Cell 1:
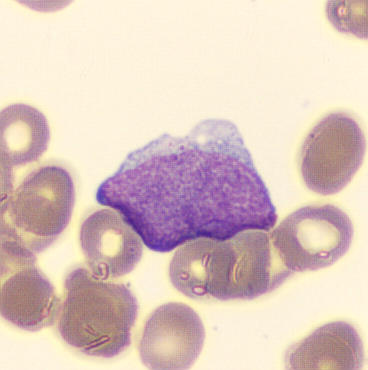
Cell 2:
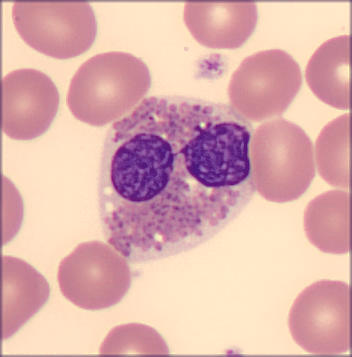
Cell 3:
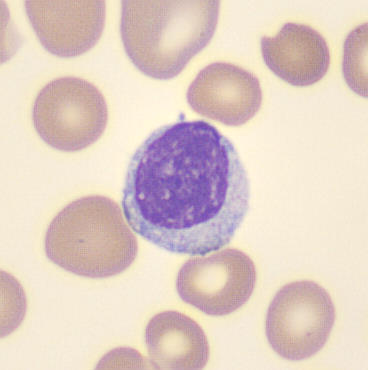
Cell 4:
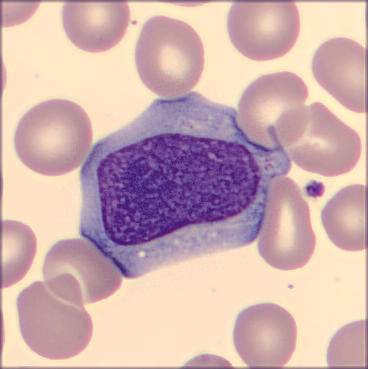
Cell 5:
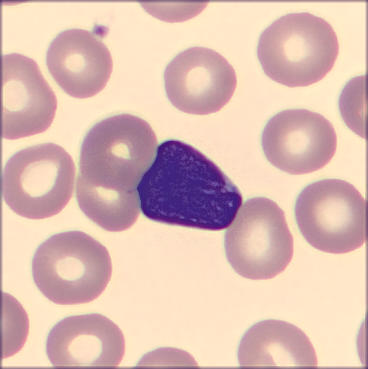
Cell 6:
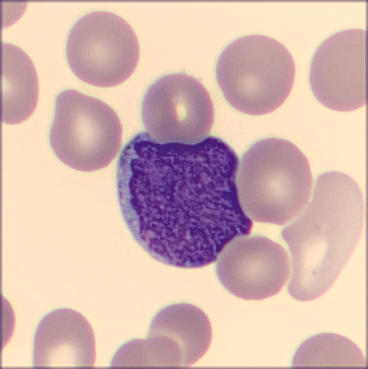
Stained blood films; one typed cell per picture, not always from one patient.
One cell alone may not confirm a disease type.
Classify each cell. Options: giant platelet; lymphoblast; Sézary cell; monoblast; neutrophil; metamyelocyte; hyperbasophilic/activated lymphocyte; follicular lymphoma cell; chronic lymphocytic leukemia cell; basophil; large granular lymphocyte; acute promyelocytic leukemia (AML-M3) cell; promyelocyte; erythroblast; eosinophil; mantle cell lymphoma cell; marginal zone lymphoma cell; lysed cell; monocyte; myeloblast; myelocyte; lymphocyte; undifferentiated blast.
Cell 1: acute promyelocytic leukemia (AML-M3) cell
Cell 2: eosinophil
Cell 3: lymphocyte
Cell 4: hyperbasophilic/activated lymphocyte
Cell 5: follicular lymphoma cell
Cell 6: undifferentiated blast